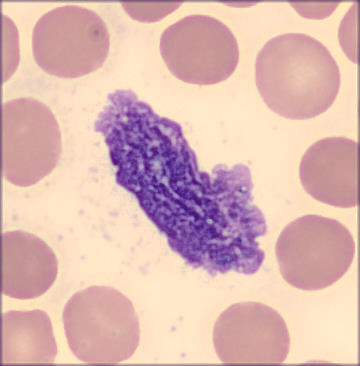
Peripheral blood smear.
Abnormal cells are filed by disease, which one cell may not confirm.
Cell type: lysed cell.